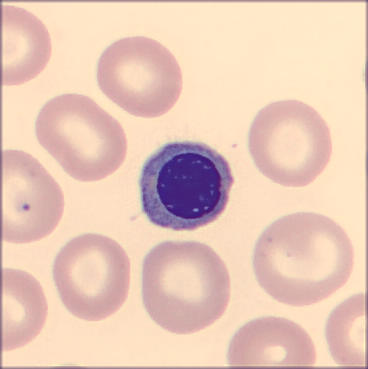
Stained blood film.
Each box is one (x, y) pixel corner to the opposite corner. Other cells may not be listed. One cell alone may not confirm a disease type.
Erythroblast: (137, 137) to (233, 231)